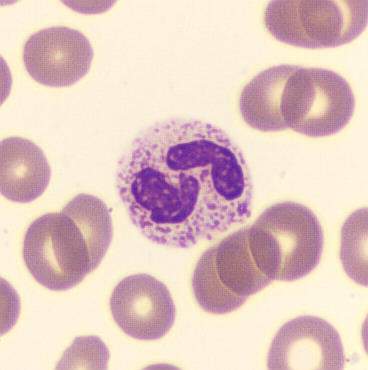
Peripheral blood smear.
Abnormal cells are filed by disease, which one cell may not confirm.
This is a neutrophil.